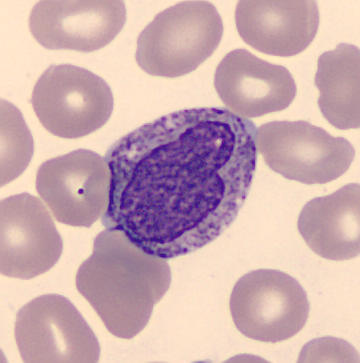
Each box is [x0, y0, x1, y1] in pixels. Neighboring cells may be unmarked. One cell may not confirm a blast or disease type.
Stained blood film.
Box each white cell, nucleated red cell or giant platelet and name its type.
Metamyelocyte: [101, 105, 258, 260]